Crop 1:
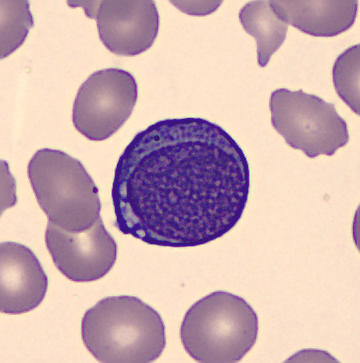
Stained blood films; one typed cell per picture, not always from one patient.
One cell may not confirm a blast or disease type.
Myeloblast.
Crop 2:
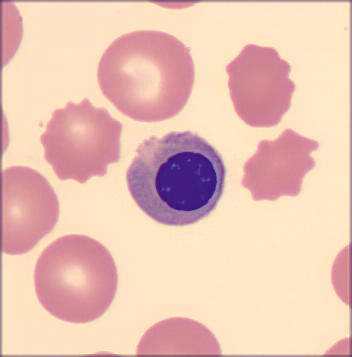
Erythroblast.
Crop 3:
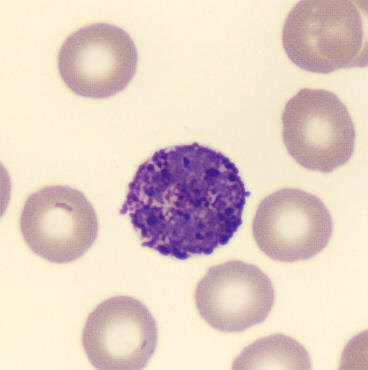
Basophil.